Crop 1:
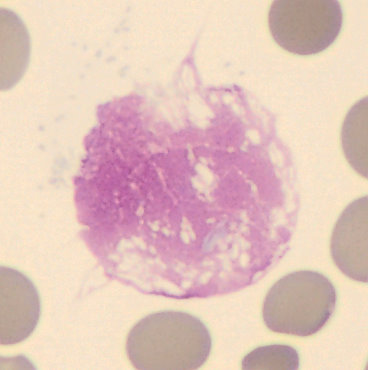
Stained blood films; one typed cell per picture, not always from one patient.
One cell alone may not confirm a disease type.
Lysed cell.
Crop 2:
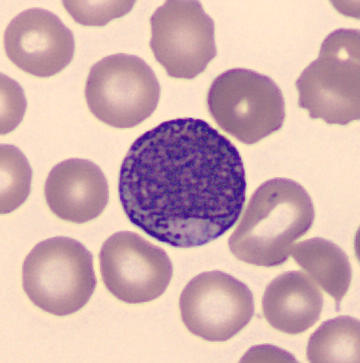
Myelocyte.
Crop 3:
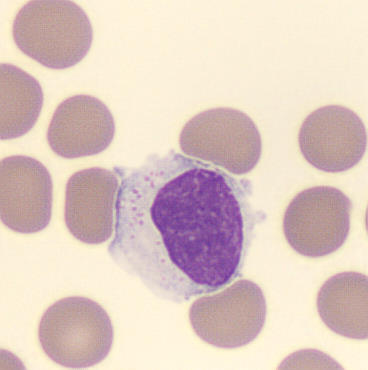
Large granular lymphocyte.
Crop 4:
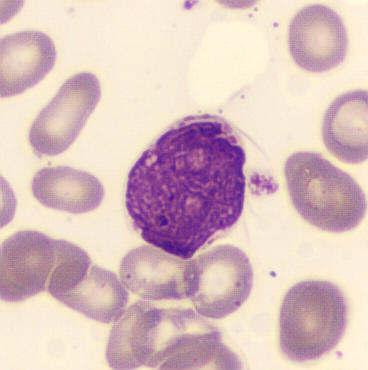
Lymphoblast.